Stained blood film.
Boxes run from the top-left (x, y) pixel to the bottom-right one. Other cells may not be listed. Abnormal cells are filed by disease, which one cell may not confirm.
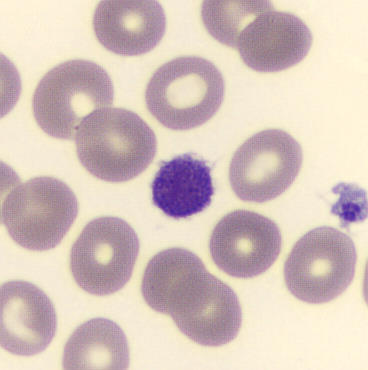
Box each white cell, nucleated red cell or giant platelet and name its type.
Giant platelet: (148, 153) to (216, 220)